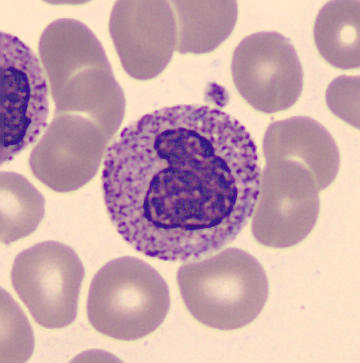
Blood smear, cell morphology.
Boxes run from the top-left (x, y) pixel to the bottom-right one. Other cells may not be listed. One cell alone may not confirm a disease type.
(100, 103) to (261, 263): metamyelocyte